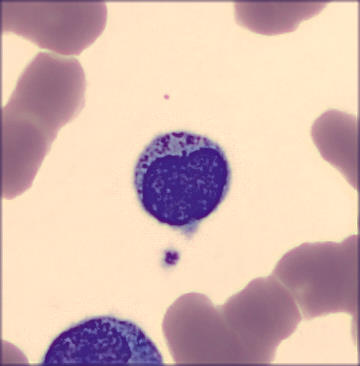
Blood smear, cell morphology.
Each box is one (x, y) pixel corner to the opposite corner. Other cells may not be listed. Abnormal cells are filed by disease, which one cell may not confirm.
(131, 127) to (232, 235): large granular lymphocyte